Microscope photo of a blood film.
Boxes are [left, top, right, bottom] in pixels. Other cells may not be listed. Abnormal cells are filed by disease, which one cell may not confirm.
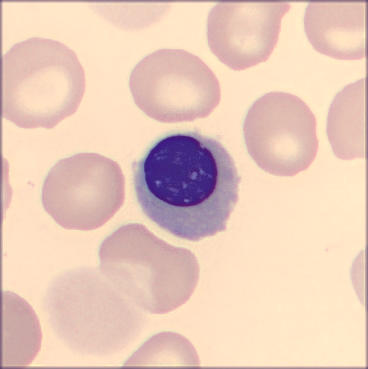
Erythroblast: [132, 129, 239, 240]